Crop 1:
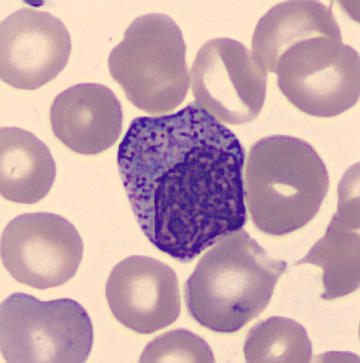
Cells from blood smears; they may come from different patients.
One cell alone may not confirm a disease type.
Promyelocyte.
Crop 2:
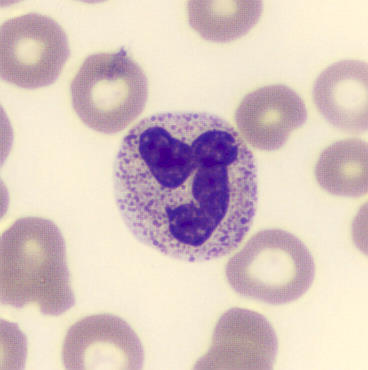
Neutrophil.